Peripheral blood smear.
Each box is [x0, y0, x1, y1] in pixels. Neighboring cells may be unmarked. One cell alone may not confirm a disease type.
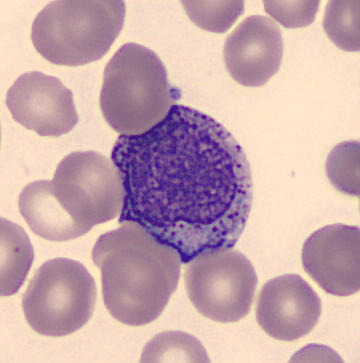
Myelocyte: [110, 104, 254, 263]